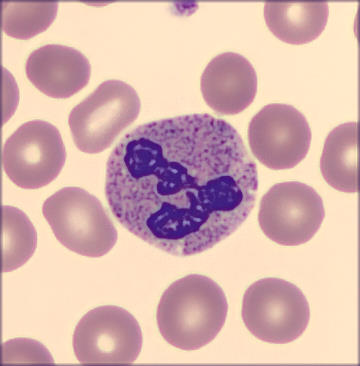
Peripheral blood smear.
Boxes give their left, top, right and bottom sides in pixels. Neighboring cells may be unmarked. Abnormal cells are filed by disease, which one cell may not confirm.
Neutrophil: left=103, top=112, right=259, bottom=259